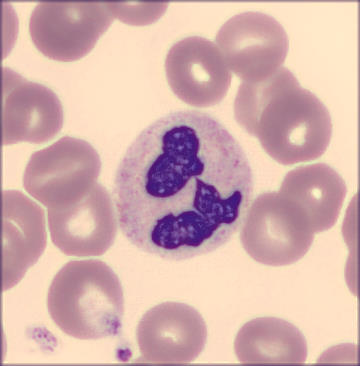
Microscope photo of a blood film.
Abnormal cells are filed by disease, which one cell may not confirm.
Neutrophil.